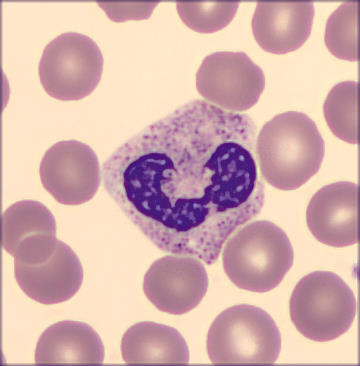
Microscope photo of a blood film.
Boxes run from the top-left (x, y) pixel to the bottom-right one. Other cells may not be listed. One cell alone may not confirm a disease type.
Neutrophil: (101, 99) to (266, 267)